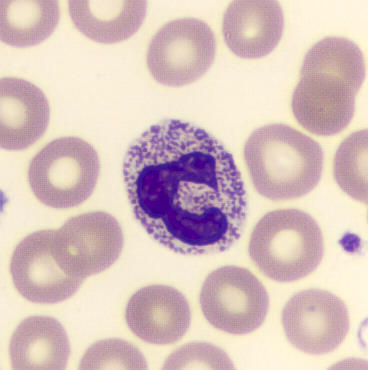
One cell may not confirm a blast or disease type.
Microscope photo of a blood film.
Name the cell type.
This is a neutrophil.